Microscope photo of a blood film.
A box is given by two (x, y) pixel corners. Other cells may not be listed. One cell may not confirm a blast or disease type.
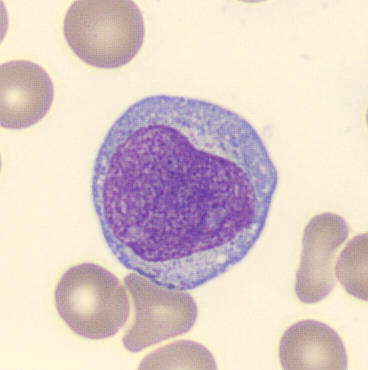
Monoblast: (88, 88)-(279, 295)